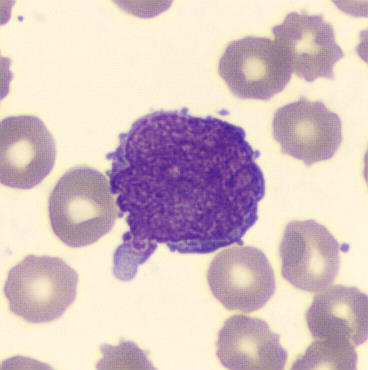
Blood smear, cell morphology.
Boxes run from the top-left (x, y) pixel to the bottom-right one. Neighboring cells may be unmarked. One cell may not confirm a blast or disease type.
(105, 108) to (267, 264): acute promyelocytic leukemia (AML-M3) cell